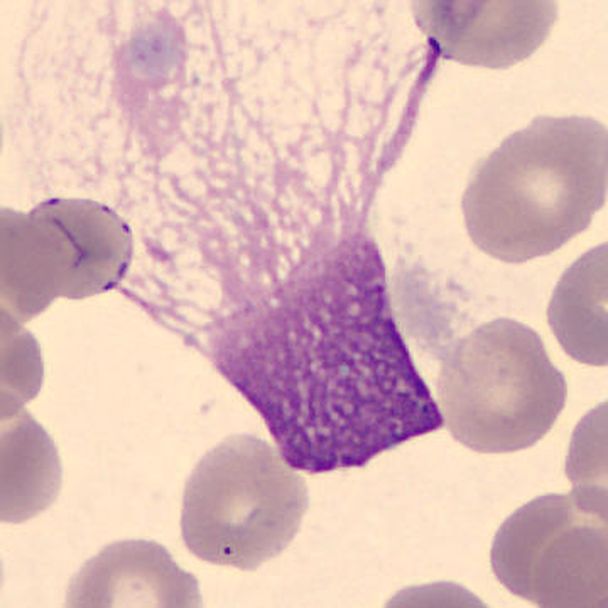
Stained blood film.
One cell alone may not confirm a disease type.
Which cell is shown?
The cell is a lysed cell.